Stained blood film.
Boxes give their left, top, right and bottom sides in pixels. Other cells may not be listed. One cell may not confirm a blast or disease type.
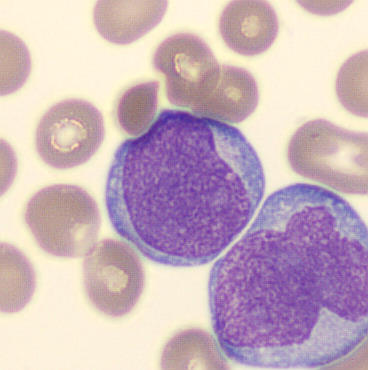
left=100, top=107, right=268, bottom=271: monoblast
left=192, top=172, right=354, bottom=370: monoblast